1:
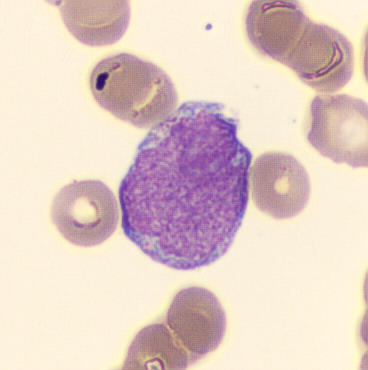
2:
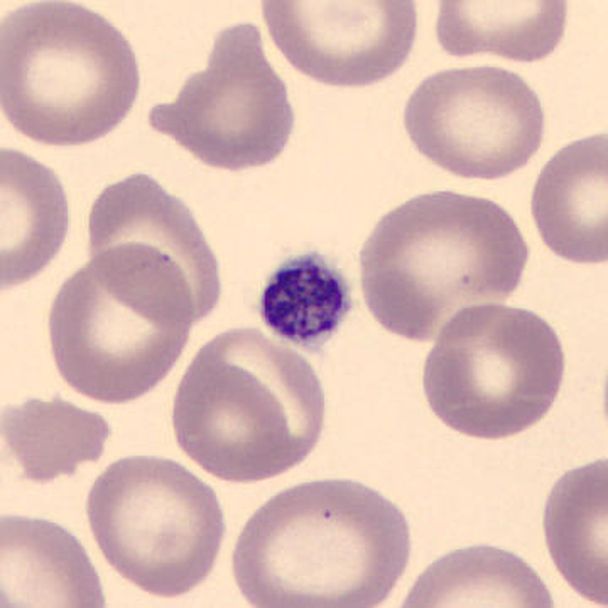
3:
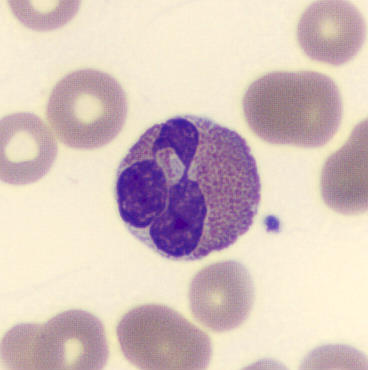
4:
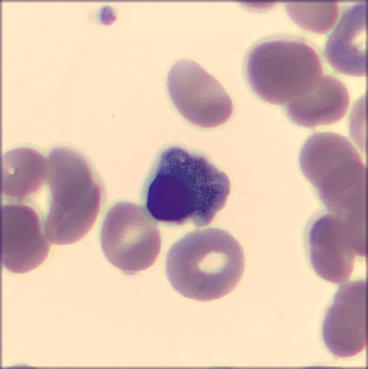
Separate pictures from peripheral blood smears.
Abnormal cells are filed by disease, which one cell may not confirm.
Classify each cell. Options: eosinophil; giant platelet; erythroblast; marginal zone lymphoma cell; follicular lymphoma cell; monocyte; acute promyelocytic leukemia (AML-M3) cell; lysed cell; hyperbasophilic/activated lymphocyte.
1: acute promyelocytic leukemia (AML-M3) cell
2: giant platelet
3: eosinophil
4: erythroblast